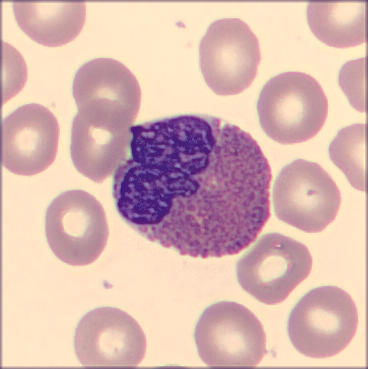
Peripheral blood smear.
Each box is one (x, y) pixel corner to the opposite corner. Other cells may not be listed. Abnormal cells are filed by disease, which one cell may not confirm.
Eosinophil: (110, 109) to (274, 260)